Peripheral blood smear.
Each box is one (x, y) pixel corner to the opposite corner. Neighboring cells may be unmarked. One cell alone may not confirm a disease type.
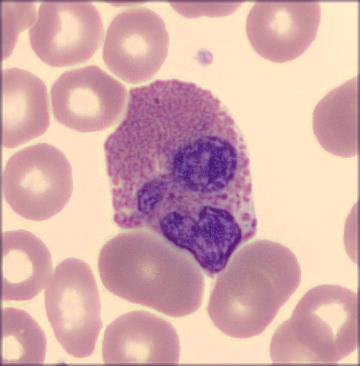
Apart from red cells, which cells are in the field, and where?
Eosinophil: (102, 79) to (256, 275)